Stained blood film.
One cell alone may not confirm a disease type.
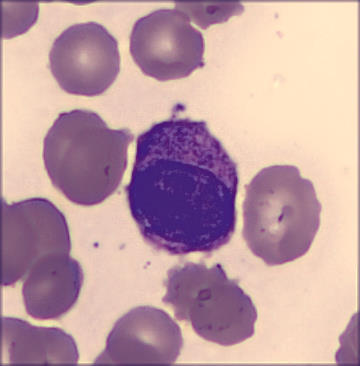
The cell is an acute promyelocytic leukemia (AML-M3) cell.